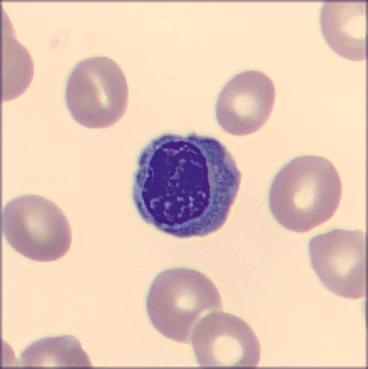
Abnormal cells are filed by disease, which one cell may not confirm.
Peripheral blood smear.
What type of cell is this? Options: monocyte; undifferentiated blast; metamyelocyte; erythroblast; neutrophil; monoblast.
Erythroblast.